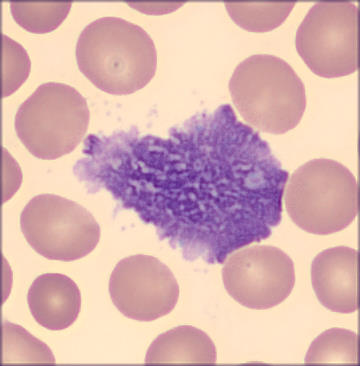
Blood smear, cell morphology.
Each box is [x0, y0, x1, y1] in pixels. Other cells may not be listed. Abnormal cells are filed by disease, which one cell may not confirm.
[77, 105, 288, 266]: lysed cell